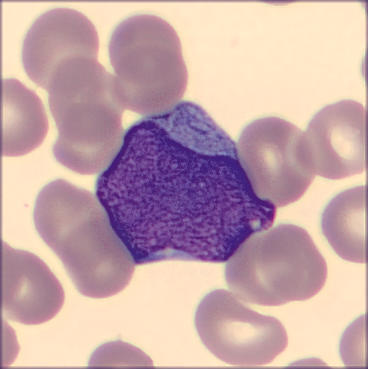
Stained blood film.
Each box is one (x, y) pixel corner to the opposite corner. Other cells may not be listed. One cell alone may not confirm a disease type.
Myeloblast: (95, 100) to (269, 265)